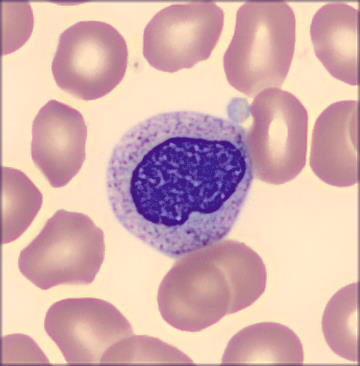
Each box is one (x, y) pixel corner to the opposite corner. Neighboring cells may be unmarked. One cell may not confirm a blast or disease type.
Blood smear, cell morphology.
(103, 105) to (254, 256): metamyelocyte